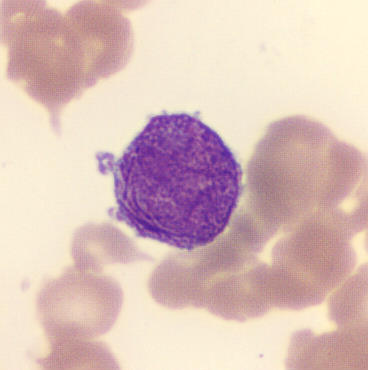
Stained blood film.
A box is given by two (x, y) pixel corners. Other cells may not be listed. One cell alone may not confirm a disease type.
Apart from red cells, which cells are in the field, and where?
Acute promyelocytic leukemia (AML-M3) cell: (111, 105)-(244, 251)